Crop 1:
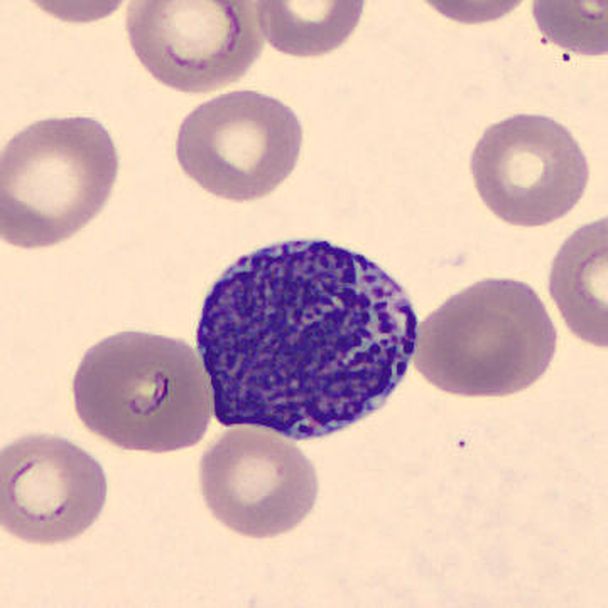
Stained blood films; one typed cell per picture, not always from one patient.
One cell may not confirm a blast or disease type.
Basophil.
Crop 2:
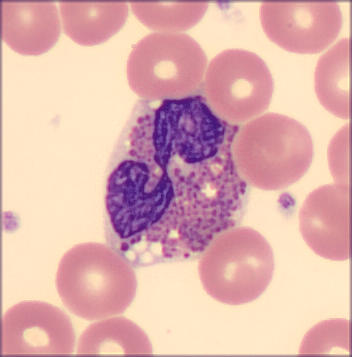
Eosinophil.
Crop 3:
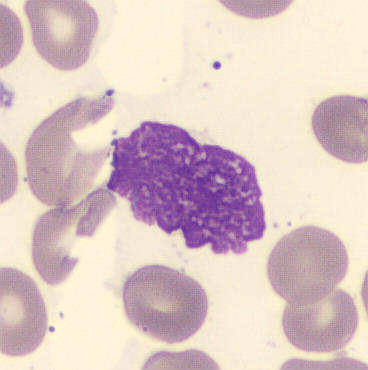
Lysed cell.